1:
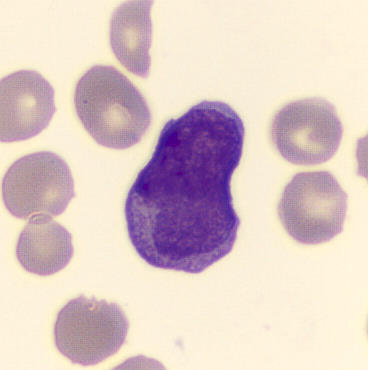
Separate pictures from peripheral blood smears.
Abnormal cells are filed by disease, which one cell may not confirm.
Acute promyelocytic leukemia (AML-M3) cell.
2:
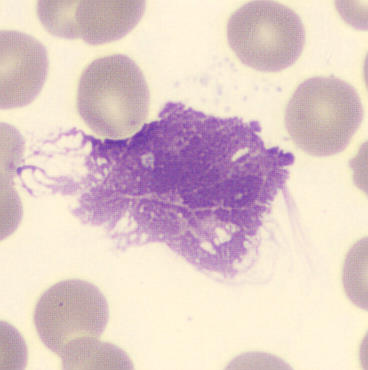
Lysed cell.
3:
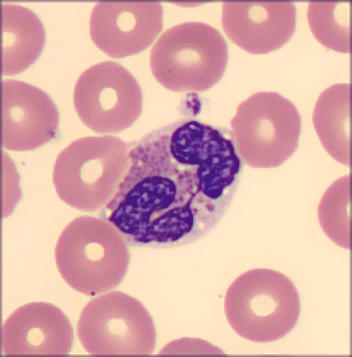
Eosinophil.
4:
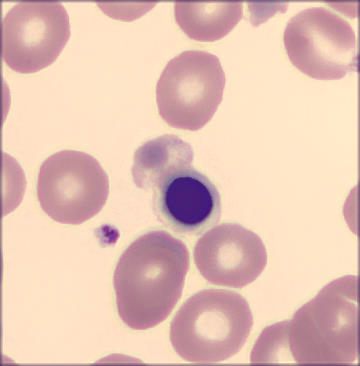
Erythroblast.